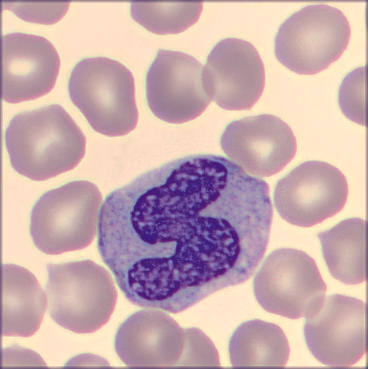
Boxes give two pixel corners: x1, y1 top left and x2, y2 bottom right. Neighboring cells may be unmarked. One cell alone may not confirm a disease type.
Microscope photo of a blood film.
Monocyte: x1=95 y1=152 x2=274 y2=315